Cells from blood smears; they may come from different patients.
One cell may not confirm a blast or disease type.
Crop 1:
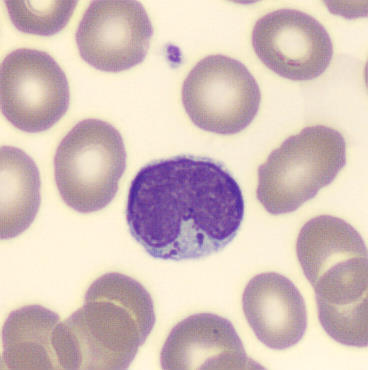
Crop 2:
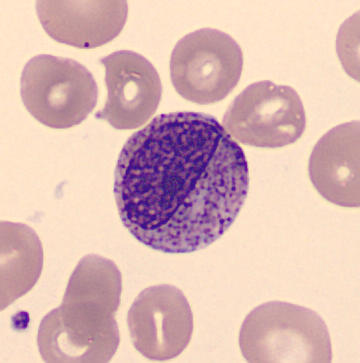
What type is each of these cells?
Crop 1: large granular lymphocyte
Crop 2: myelocyte